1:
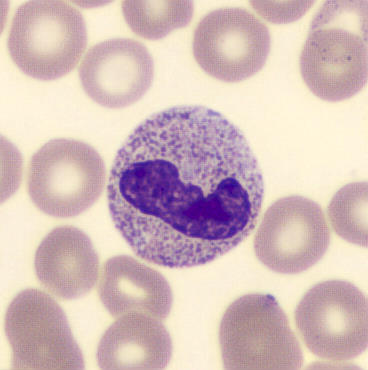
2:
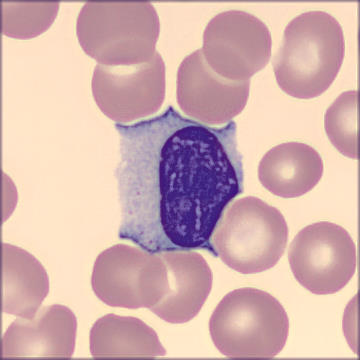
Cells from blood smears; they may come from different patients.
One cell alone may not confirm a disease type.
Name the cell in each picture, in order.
1: neutrophil
2: large granular lymphocyte